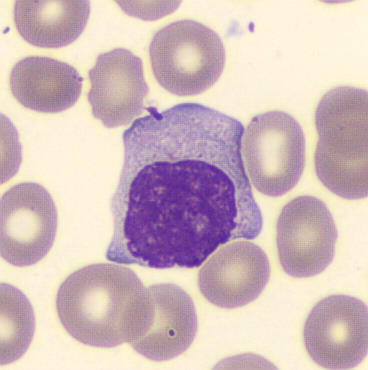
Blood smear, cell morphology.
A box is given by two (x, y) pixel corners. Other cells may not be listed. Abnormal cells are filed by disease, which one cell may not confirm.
Hyperbasophilic/activated lymphocyte: (106, 102)-(262, 271)